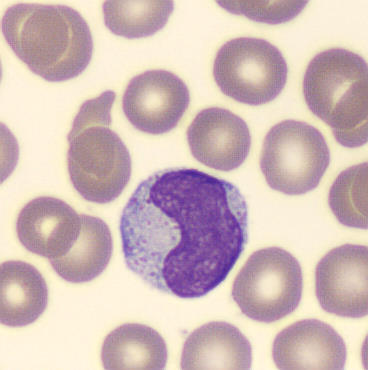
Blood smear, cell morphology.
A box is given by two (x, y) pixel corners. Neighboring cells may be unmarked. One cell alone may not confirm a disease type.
(116, 163)-(251, 299): large granular lymphocyte